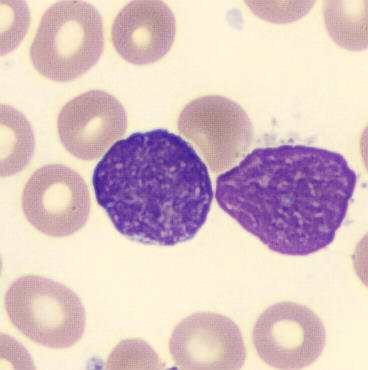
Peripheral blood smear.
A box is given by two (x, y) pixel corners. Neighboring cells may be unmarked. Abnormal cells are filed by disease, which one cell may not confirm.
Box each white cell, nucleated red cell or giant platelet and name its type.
Mantle cell lymphoma cell: (91, 125)-(214, 250)
Lysed cell: (209, 135)-(347, 258)